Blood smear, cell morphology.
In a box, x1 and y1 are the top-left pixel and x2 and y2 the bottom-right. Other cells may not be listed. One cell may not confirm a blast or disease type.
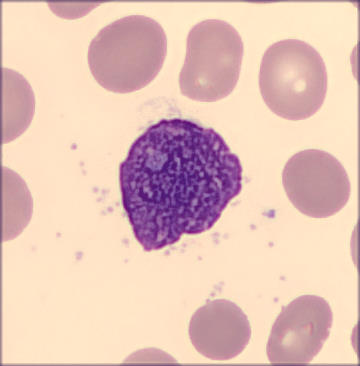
Lysed cell: x1=118 y1=113 x2=242 y2=255